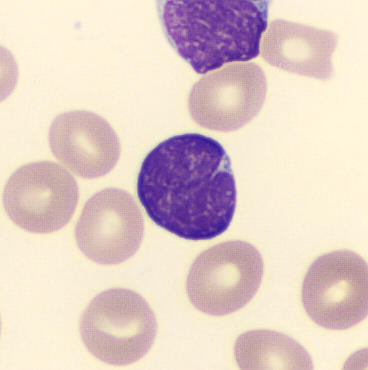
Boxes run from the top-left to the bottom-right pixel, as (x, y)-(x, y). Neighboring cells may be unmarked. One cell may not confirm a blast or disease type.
Blood smear, cell morphology.
(134, 128)-(240, 242): mantle cell lymphoma cell